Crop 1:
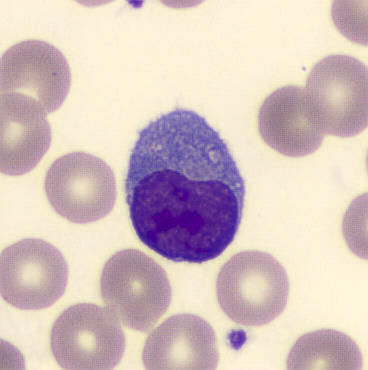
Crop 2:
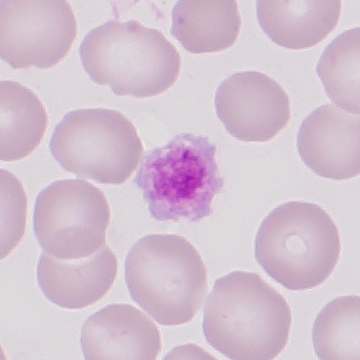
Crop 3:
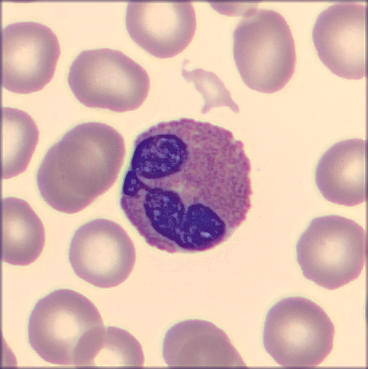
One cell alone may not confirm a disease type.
Cells from blood smears; they may come from different patients.
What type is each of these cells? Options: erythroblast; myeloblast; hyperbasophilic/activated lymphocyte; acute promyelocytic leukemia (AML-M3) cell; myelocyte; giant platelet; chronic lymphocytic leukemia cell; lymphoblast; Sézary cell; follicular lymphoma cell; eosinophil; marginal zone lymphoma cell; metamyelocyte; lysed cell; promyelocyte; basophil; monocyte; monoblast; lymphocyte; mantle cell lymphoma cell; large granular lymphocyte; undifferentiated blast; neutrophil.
Crop 1: hyperbasophilic/activated lymphocyte
Crop 2: giant platelet
Crop 3: eosinophil